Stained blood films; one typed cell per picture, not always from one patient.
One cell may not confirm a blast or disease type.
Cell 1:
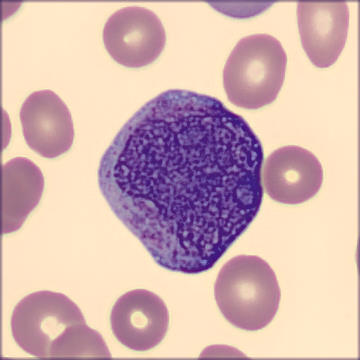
Acute promyelocytic leukemia (AML-M3) cell.
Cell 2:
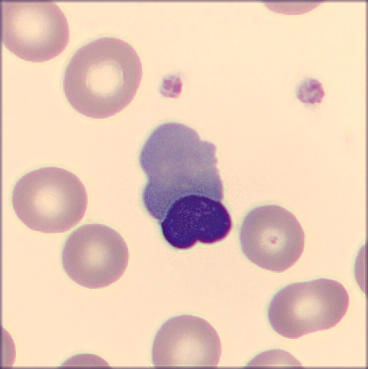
Erythroblast.